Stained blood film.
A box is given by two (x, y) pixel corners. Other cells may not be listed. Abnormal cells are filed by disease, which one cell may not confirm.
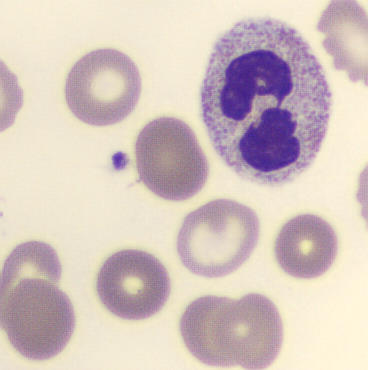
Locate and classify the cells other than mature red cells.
Neutrophil: (198, 16)-(334, 185)